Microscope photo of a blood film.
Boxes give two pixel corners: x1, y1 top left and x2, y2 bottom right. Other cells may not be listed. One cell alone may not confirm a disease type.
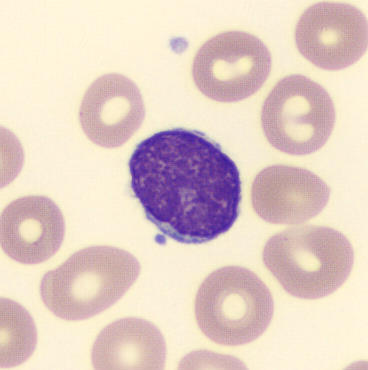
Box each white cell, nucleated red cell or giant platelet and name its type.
Mantle cell lymphoma cell: x1=127 y1=124 x2=244 y2=246